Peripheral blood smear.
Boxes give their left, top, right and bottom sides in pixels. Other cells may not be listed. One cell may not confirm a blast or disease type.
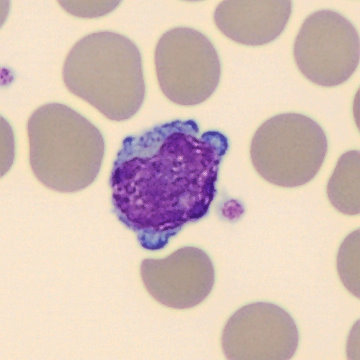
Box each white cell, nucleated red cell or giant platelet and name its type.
Lymphocyte: left=106, top=113, right=230, bottom=253